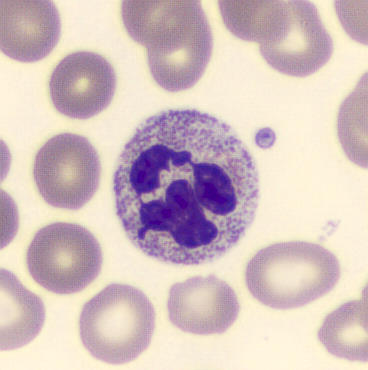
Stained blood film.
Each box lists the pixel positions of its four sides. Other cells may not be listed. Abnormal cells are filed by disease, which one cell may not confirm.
Neutrophil: left=108, top=106, right=263, bottom=269